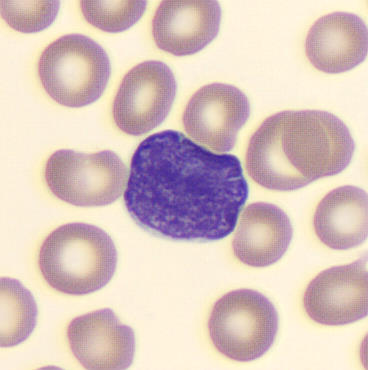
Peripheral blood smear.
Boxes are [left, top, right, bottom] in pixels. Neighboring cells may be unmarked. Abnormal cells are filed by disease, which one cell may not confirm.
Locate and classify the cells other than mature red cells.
Mantle cell lymphoma cell: [123, 126, 250, 246]